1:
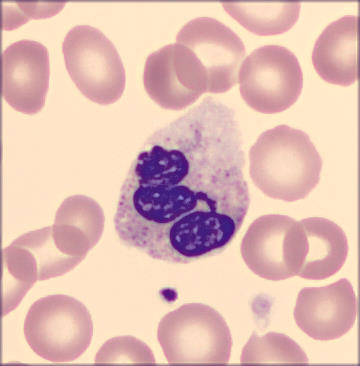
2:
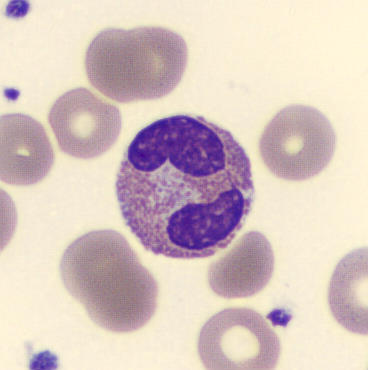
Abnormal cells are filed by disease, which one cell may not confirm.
Cells from blood smears; they may come from different patients.
1: neutrophil
2: eosinophil